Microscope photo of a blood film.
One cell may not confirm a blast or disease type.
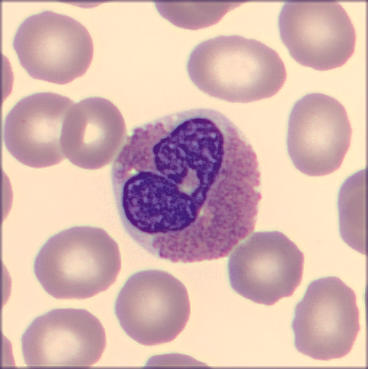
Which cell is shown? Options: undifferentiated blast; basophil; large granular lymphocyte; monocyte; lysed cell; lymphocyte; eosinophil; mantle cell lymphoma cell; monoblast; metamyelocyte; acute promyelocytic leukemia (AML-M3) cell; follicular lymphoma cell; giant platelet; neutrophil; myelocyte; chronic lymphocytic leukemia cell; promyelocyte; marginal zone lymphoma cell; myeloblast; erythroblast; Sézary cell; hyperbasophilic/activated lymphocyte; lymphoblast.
Eosinophil.